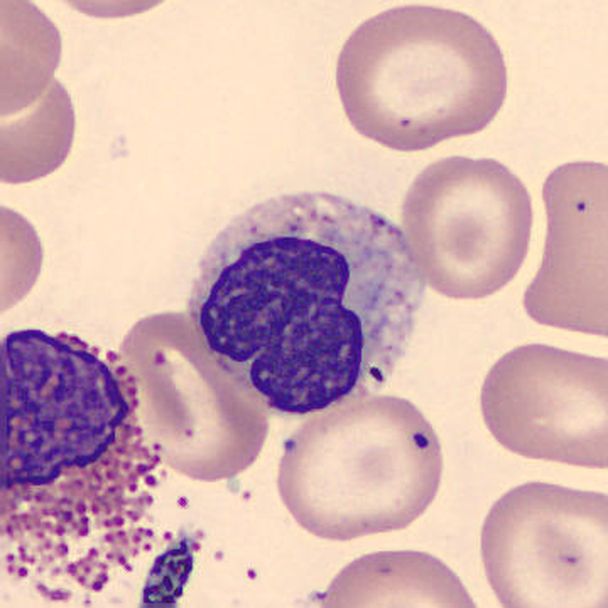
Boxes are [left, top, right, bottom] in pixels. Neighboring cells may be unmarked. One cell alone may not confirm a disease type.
Stained blood film.
[189, 189, 425, 418]: metamyelocyte